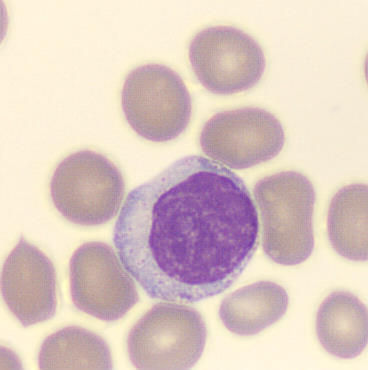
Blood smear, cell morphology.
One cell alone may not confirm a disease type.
Large granular lymphocyte.